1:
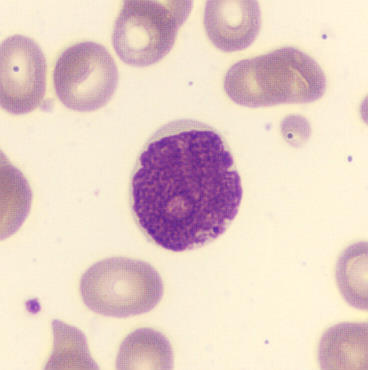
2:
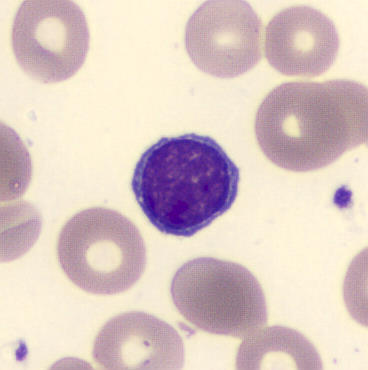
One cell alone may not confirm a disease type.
Stained blood films; one typed cell per picture, not always from one patient.
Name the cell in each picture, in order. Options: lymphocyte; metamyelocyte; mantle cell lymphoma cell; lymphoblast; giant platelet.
1: lymphoblast
2: lymphocyte